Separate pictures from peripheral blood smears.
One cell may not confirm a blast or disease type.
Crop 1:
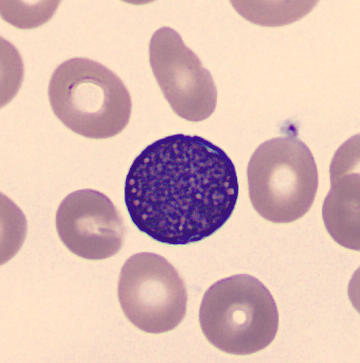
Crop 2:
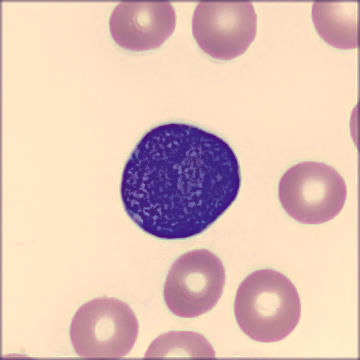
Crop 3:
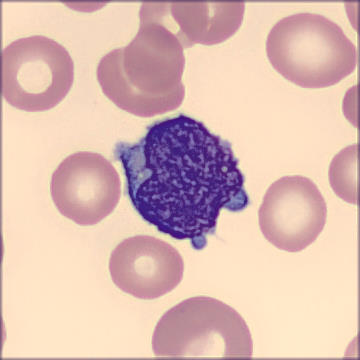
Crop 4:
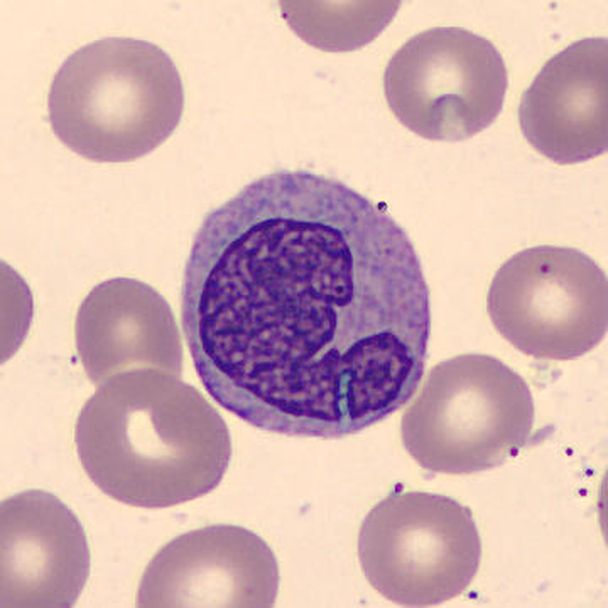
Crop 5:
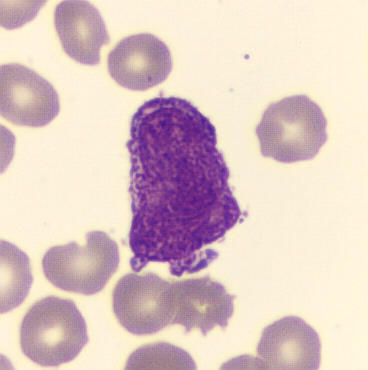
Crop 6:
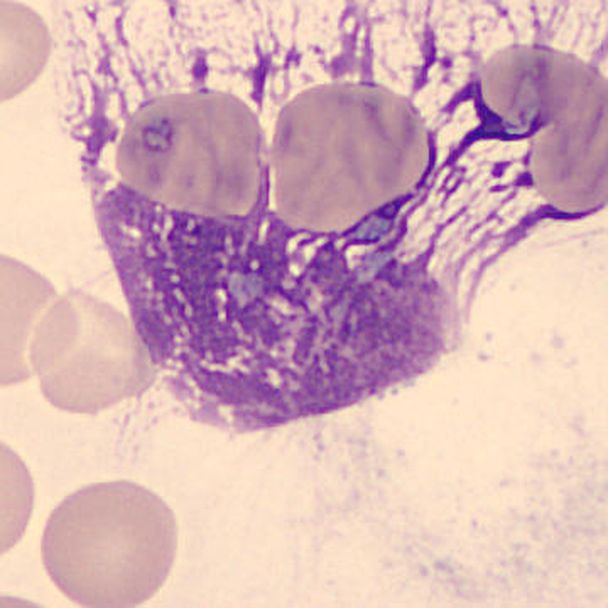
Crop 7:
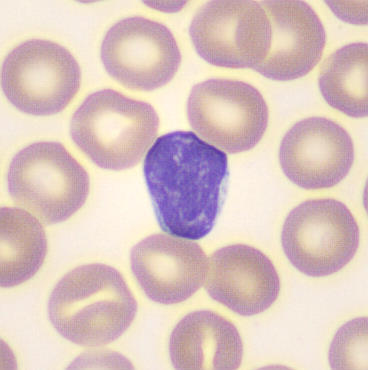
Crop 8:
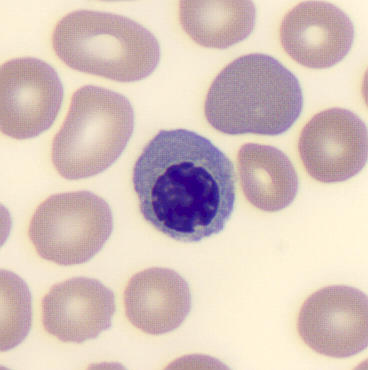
Crop 1: monoblast
Crop 2: acute promyelocytic leukemia (AML-M3) cell
Crop 3: undifferentiated blast
Crop 4: monocyte
Crop 5: acute promyelocytic leukemia (AML-M3) cell
Crop 6: lysed cell
Crop 7: chronic lymphocytic leukemia cell
Crop 8: erythroblast